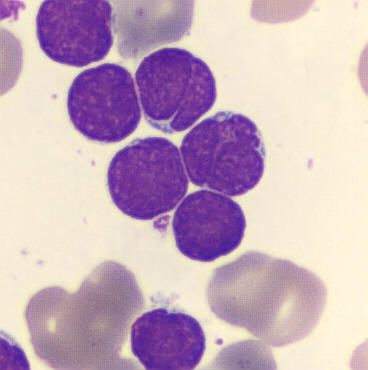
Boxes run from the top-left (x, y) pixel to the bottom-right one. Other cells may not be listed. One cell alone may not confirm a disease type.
Microscope photo of a blood film.
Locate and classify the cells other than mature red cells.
Follicular lymphoma cell: (30, 0) to (117, 50)
Follicular lymphoma cell: (41, 62) to (148, 139)
Follicular lymphoma cell: (105, 134) to (187, 218)
Follicular lymphoma cell: (122, 301) to (236, 370)
Follicular lymphoma cell: (134, 46) to (220, 133)
Follicular lymphoma cell: (171, 189) to (248, 263)
Follicular lymphoma cell: (180, 107) to (269, 196)
7 cells are marked: follicular lymphoma cell (7).